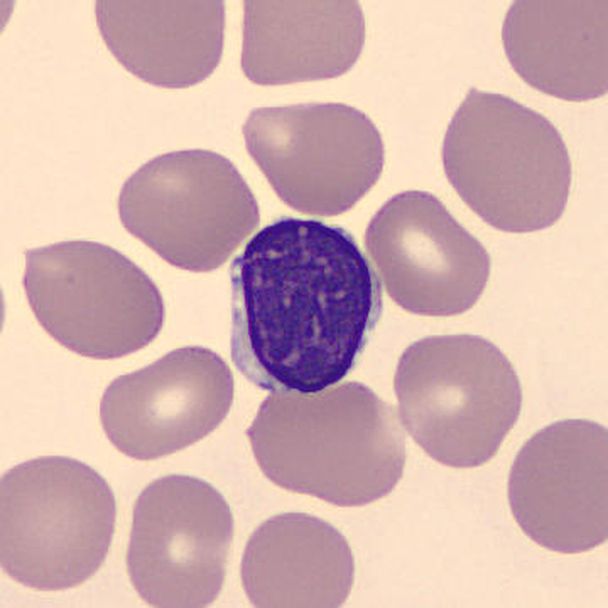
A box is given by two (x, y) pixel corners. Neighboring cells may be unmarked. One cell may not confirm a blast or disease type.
Stained blood film.
Chronic lymphocytic leukemia cell: (229, 218)-(379, 396)